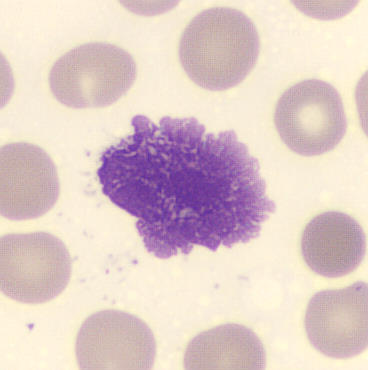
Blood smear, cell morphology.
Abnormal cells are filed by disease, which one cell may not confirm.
Cell type: lysed cell.